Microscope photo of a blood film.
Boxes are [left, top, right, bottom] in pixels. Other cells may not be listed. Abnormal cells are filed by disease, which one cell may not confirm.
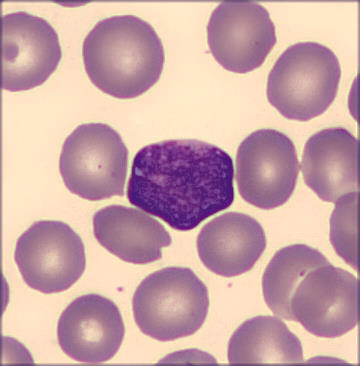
[125, 136, 235, 229]: follicular lymphoma cell